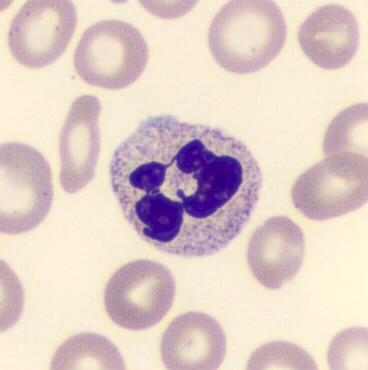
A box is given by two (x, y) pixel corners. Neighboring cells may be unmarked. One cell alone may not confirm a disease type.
Microscope photo of a blood film.
(107, 111)-(264, 260): neutrophil